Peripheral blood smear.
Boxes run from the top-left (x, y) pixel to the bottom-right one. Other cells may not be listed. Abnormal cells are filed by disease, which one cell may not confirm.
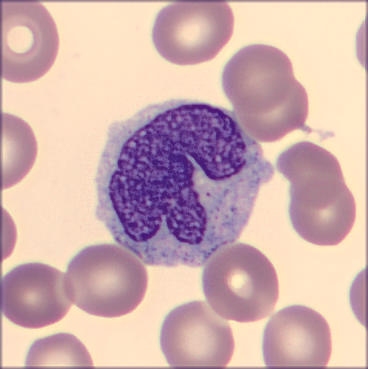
Monocyte: (95, 97) to (267, 270)